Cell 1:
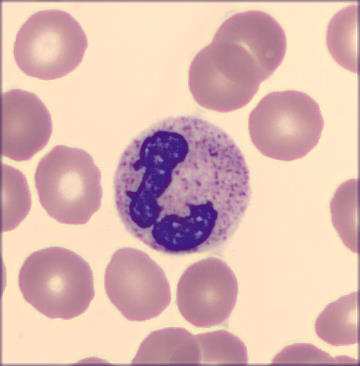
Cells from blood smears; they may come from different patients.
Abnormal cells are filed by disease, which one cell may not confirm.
Neutrophil.
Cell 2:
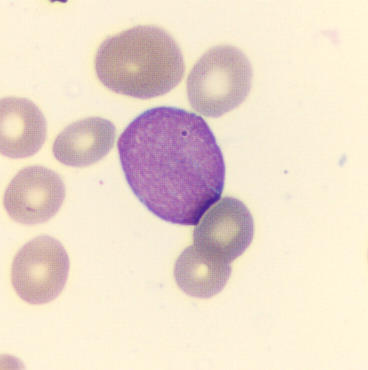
Lymphoblast.
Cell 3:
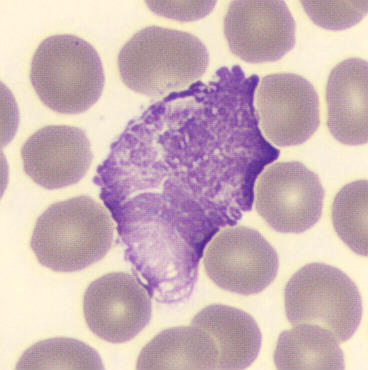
Lysed cell.
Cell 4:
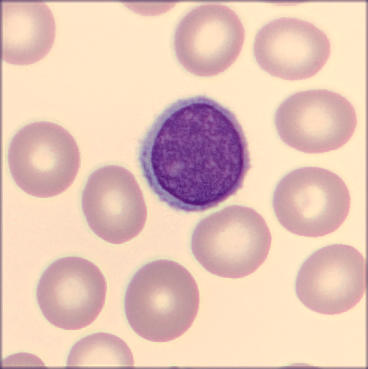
Marginal zone lymphoma cell.
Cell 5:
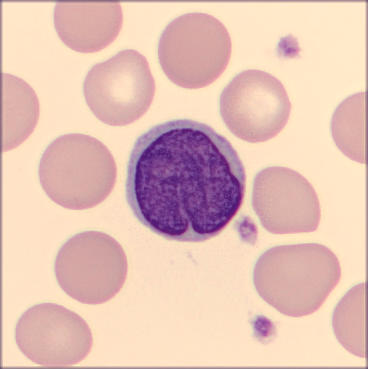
Sézary cell.
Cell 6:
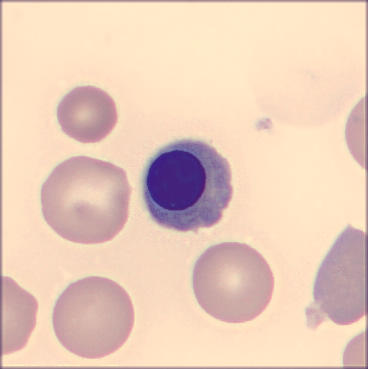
Erythroblast.